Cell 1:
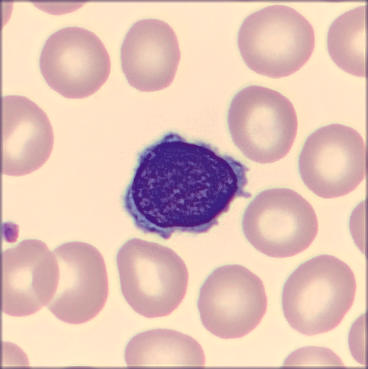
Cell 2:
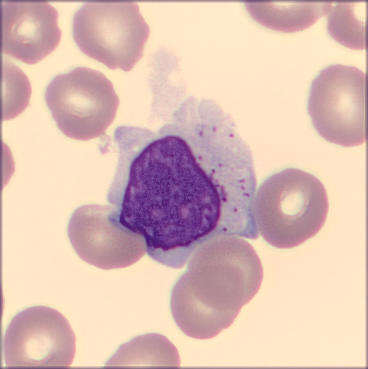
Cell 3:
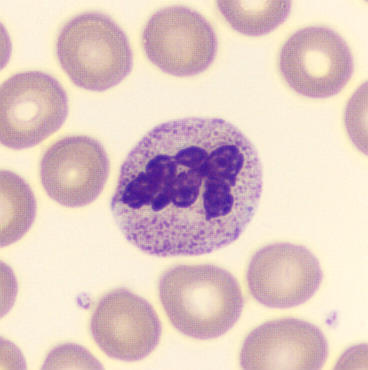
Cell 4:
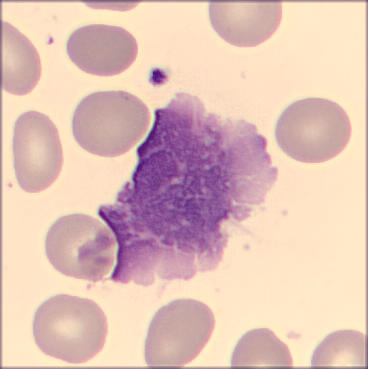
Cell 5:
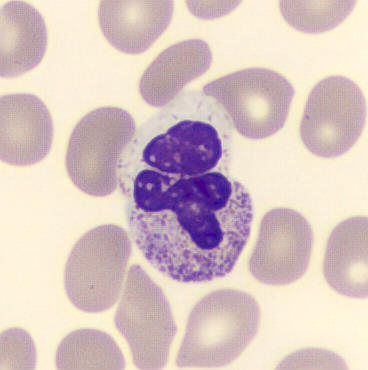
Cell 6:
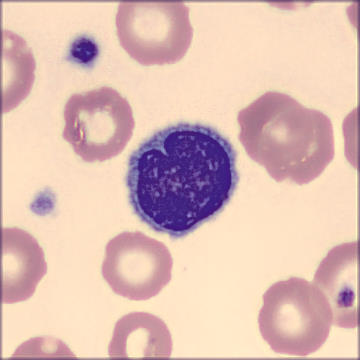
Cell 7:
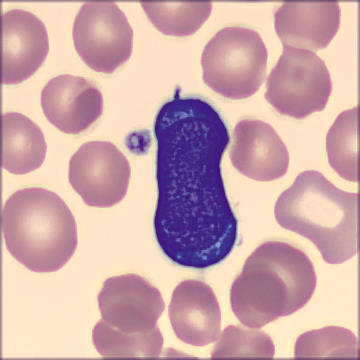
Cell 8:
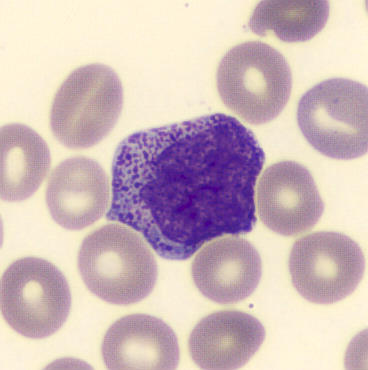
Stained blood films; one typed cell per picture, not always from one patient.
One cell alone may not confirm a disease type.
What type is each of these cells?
Cell 1: lymphocyte
Cell 2: large granular lymphocyte
Cell 3: neutrophil
Cell 4: lysed cell
Cell 5: neutrophil
Cell 6: large granular lymphocyte
Cell 7: lymphoblast
Cell 8: promyelocyte